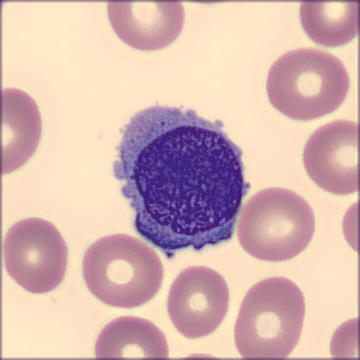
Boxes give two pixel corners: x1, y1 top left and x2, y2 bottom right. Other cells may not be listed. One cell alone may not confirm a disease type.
Stained blood film.
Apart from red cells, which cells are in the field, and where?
Acute promyelocytic leukemia (AML-M3) cell: x1=113 y1=103 x2=249 y2=253